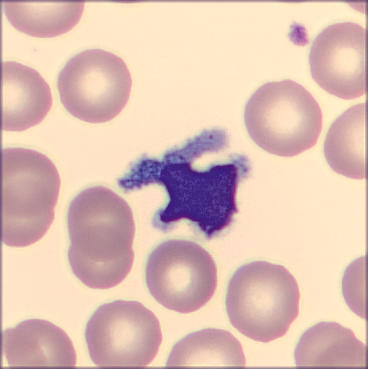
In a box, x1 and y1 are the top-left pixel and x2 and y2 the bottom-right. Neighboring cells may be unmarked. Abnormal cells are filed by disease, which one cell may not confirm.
Stained blood film.
x1=121 y1=127 x2=249 y2=240: lymphocyte